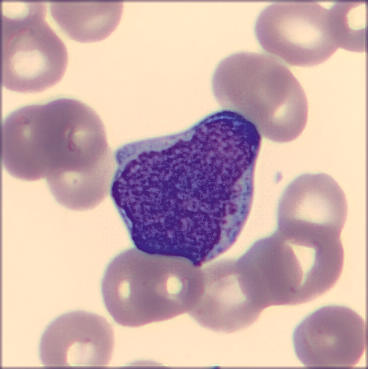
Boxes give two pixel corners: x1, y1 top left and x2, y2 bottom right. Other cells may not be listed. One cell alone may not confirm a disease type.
Peripheral blood smear.
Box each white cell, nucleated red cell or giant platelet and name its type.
Myeloblast: x1=108 y1=110 x2=261 y2=267